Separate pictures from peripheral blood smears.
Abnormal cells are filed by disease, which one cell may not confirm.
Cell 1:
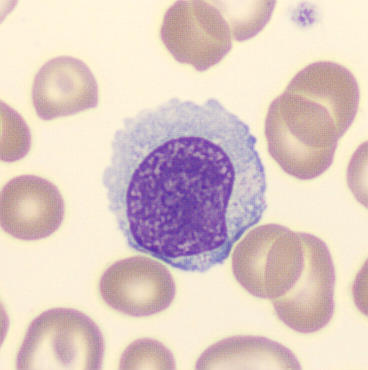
Hyperbasophilic/activated lymphocyte.
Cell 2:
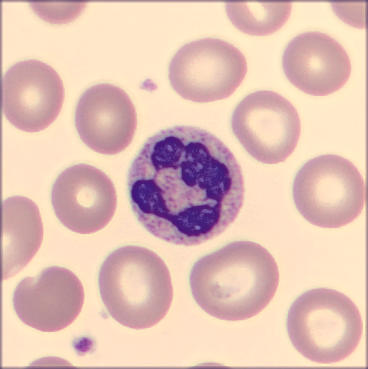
Neutrophil.
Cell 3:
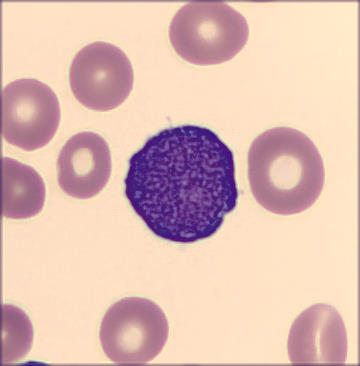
Lymphoblast.